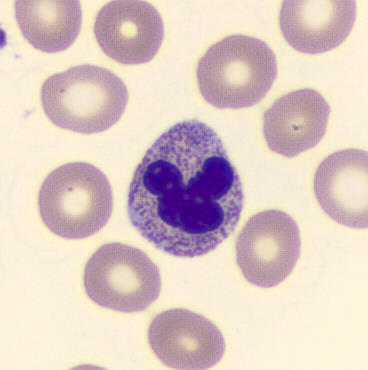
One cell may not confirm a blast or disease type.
Microscope photo of a blood film.
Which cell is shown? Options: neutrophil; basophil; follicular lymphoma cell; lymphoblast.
The cell is a neutrophil.